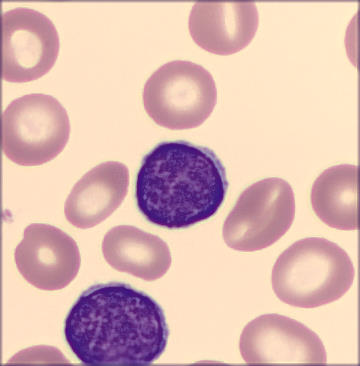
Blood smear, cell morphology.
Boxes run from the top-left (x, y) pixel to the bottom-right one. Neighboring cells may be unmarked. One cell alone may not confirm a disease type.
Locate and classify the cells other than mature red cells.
Chronic lymphocytic leukemia cell: (64, 281) to (169, 364)
Chronic lymphocytic leukemia cell: (132, 137) to (229, 230)